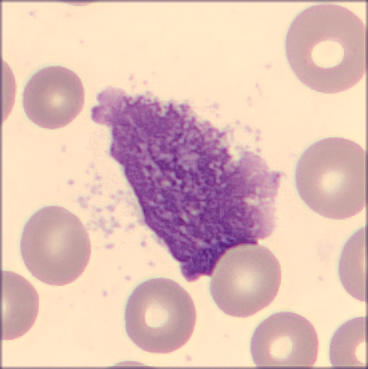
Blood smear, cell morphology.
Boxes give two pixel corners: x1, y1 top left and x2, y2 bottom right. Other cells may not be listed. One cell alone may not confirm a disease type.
Lysed cell: x1=98 y1=91 x2=282 y2=281